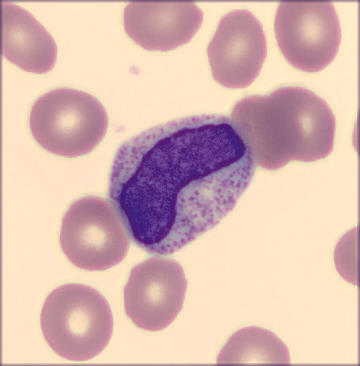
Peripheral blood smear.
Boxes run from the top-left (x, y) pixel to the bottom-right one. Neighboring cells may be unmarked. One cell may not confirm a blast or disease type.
Neutrophil: (106, 113) to (255, 258)